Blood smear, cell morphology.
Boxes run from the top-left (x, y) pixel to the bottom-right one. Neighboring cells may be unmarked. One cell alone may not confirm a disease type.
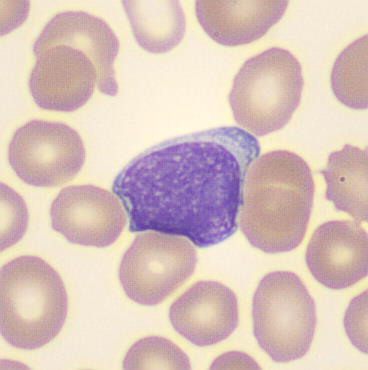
Undifferentiated blast: (111, 123) to (261, 250)